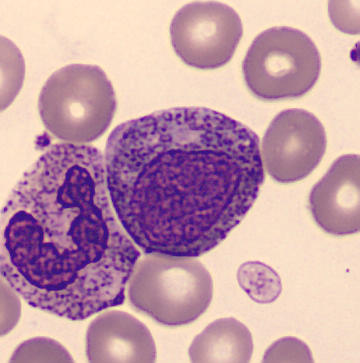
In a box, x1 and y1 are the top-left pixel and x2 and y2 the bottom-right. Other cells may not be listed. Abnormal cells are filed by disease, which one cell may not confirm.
Peripheral blood smear.
Neutrophil: x1=0 y1=140 x2=138 y2=322
Promyelocyte: x1=105 y1=104 x2=264 y2=259